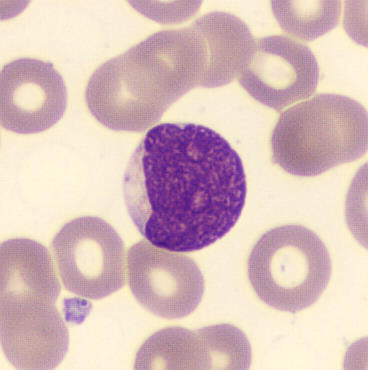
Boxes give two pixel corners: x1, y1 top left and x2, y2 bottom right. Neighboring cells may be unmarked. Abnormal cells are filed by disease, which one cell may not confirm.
Stained blood film.
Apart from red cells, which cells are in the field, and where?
Myeloblast or undifferentiated blast (labeled differently on repeated readings): x1=122 y1=120 x2=250 y2=254